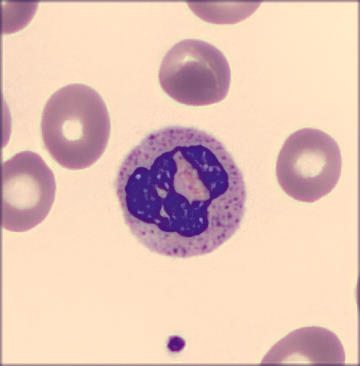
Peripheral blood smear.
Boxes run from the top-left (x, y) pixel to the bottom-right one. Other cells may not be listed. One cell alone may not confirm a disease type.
Neutrophil: (114, 122) to (247, 260)